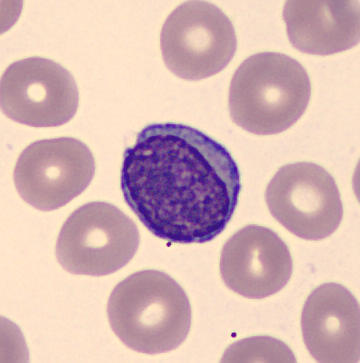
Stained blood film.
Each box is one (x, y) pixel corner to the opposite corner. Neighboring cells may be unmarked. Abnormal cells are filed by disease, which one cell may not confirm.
(119, 121) to (242, 246): chronic lymphocytic leukemia cell